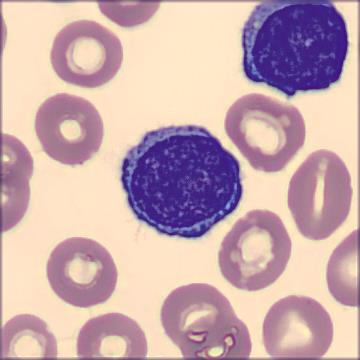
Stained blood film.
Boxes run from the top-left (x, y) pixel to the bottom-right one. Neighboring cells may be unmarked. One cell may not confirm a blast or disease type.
Lymphocyte: (115, 123) to (241, 244)
Lymphocyte: (239, 0) to (351, 98)